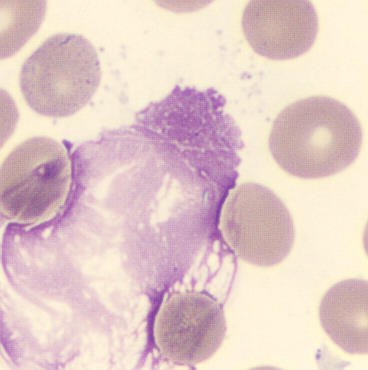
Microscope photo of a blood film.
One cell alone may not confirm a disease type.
Lysed cell.